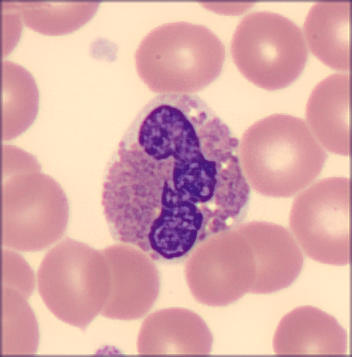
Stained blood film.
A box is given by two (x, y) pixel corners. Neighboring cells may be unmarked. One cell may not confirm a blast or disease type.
(99, 90)-(249, 262): eosinophil